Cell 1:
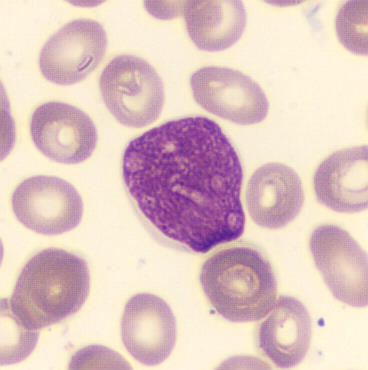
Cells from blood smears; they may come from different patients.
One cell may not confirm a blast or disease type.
Lymphoblast.
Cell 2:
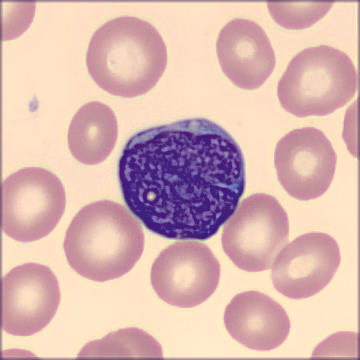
Undifferentiated blast.